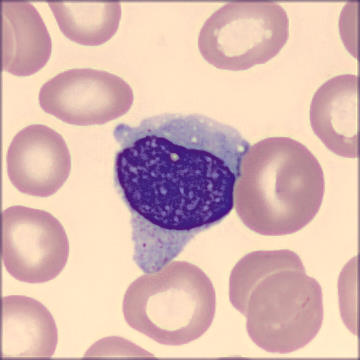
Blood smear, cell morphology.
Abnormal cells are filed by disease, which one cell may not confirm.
The cell is a large granular lymphocyte.